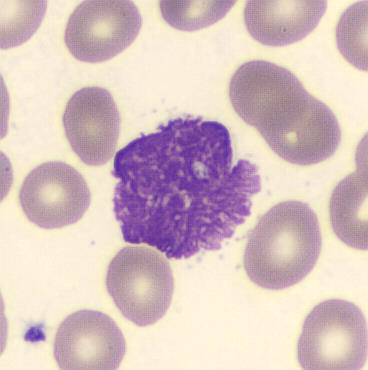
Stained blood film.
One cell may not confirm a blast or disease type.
This is a lysed cell.